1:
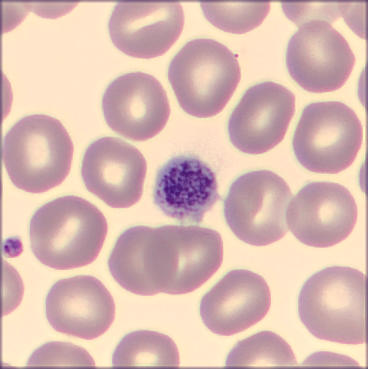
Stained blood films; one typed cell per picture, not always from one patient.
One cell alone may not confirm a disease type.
Giant platelet.
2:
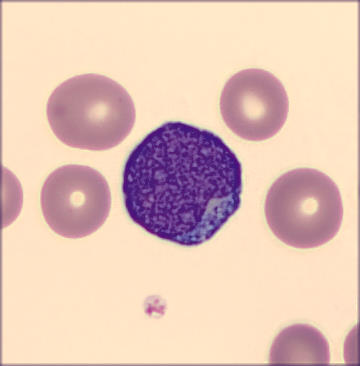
Lymphoblast.
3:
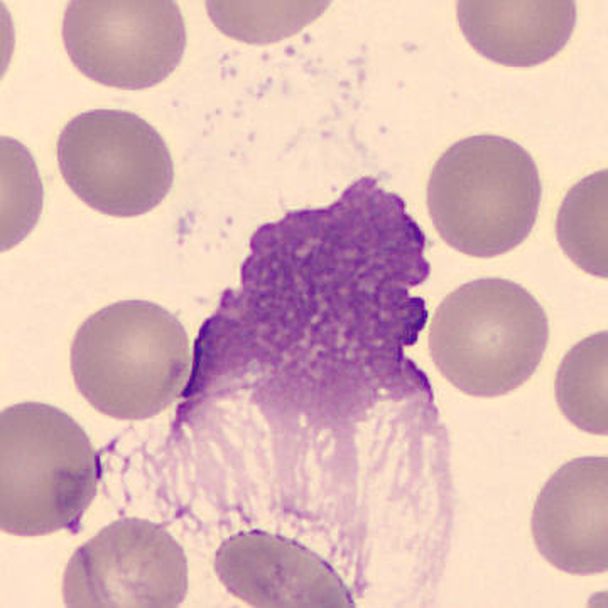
Lysed cell.
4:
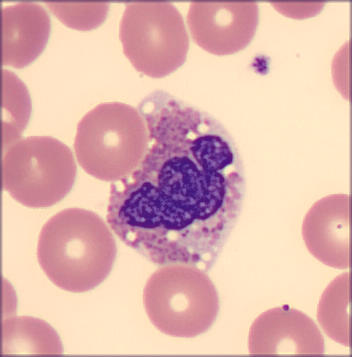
Eosinophil.
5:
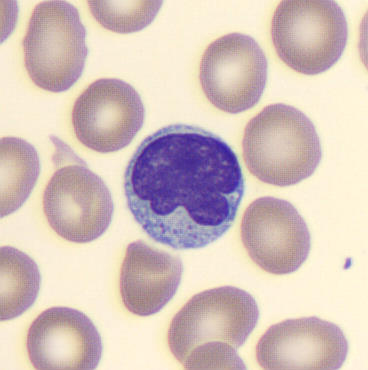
Large granular lymphocyte.
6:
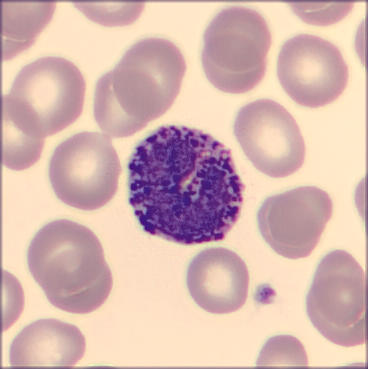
Basophil.